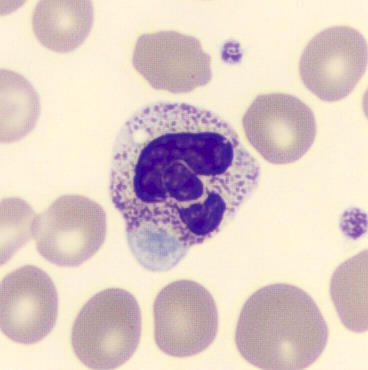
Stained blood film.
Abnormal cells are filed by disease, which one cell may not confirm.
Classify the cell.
The cell is a neutrophil.